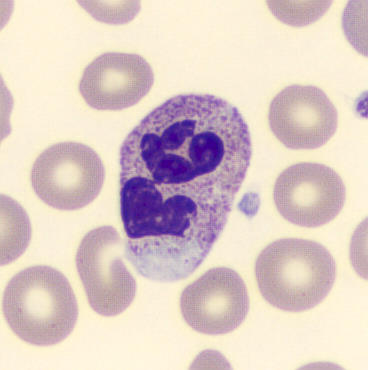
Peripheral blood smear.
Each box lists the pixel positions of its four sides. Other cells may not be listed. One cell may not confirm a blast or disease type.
Neutrophil: left=115, top=88, right=254, bottom=286